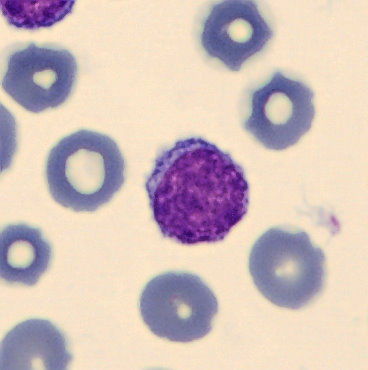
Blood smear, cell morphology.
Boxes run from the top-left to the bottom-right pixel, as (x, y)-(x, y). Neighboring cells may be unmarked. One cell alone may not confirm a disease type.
(0, 0)-(84, 32): chronic lymphocytic leukemia cell
(143, 134)-(250, 247): chronic lymphocytic leukemia cell